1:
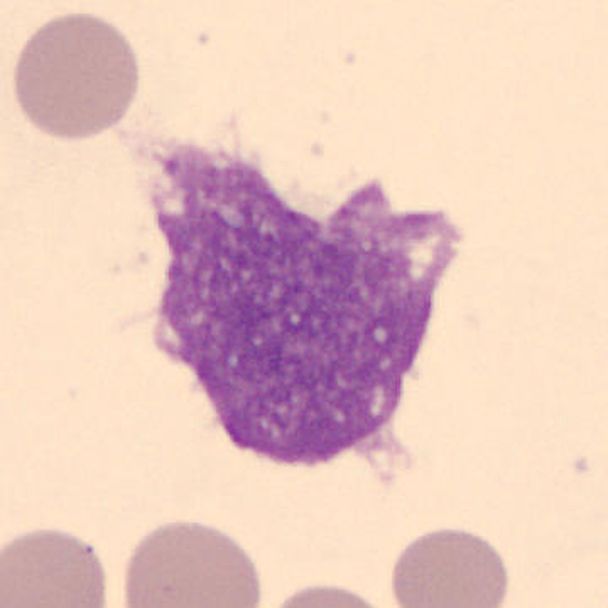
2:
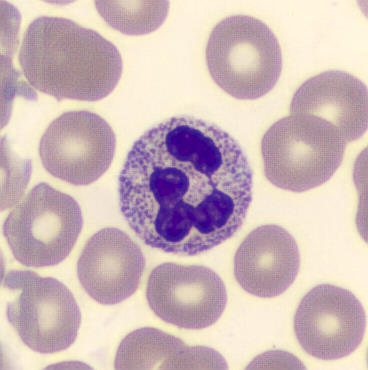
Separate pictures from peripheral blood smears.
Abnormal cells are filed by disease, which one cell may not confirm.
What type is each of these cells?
1: lysed cell
2: neutrophil